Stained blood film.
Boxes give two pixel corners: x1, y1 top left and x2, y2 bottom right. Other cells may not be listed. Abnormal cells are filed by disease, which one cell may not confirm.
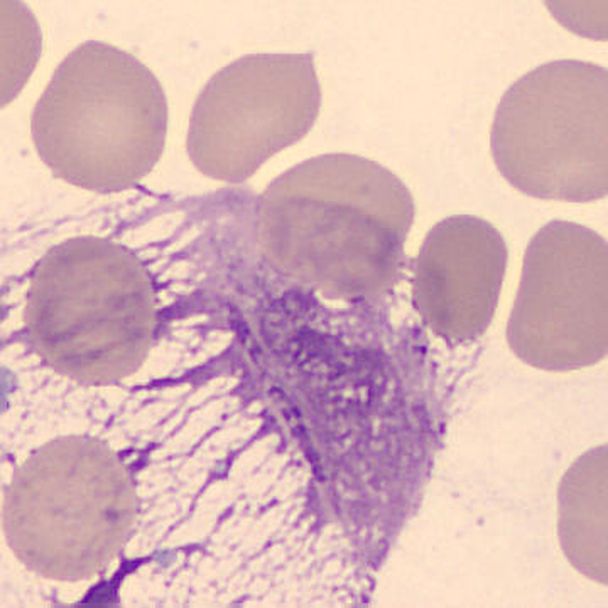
Lysed cell: x1=16 y1=176 x2=466 y2=603